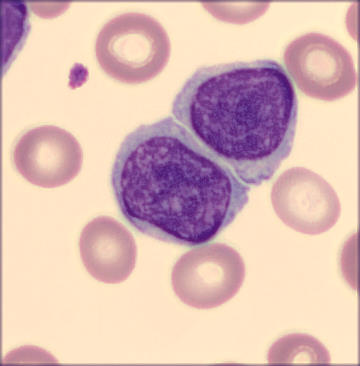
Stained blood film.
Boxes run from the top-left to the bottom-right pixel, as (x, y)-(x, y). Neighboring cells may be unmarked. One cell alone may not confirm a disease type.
(110, 116)-(245, 248): chronic lymphocytic leukemia cell
(173, 59)-(299, 183): chronic lymphocytic leukemia cell